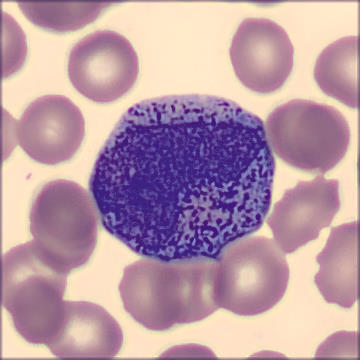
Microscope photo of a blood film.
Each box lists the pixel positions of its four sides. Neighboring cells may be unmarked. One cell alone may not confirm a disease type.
Acute promyelocytic leukemia (AML-M3) cell: left=86, top=89, right=278, bottom=265